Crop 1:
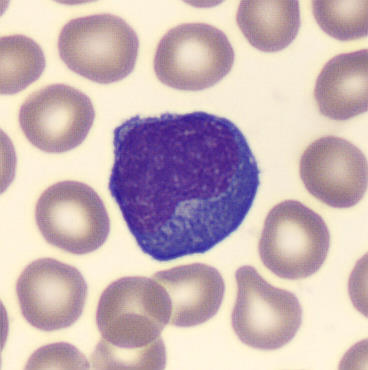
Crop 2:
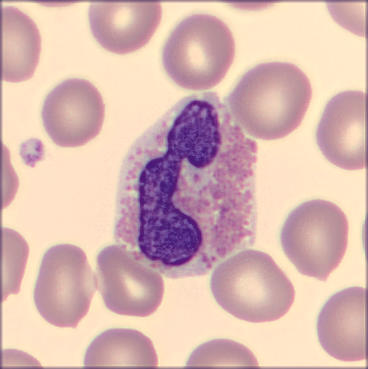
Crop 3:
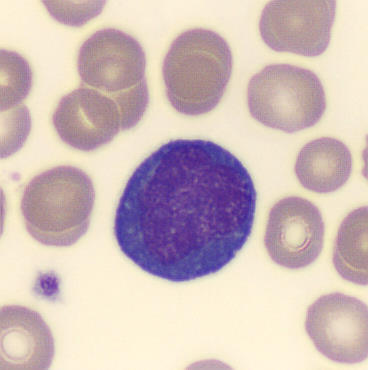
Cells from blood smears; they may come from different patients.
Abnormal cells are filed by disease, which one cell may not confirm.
Crop 1: hyperbasophilic/activated lymphocyte
Crop 2: eosinophil
Crop 3: hyperbasophilic/activated lymphocyte